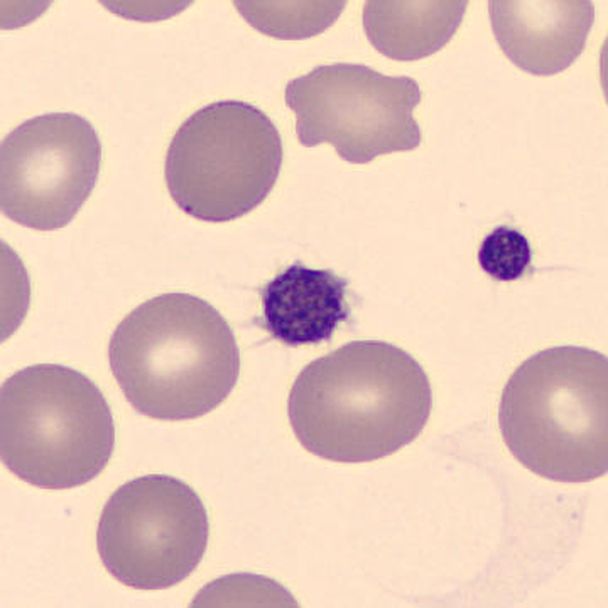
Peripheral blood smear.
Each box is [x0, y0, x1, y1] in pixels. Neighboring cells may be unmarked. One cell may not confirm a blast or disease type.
Giant platelet: [249, 252, 361, 396]